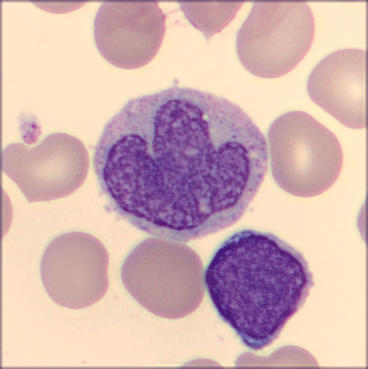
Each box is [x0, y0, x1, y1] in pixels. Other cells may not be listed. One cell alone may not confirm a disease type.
Peripheral blood smear.
[94, 83, 268, 243]: monocyte
[204, 229, 308, 340]: lymphocyte